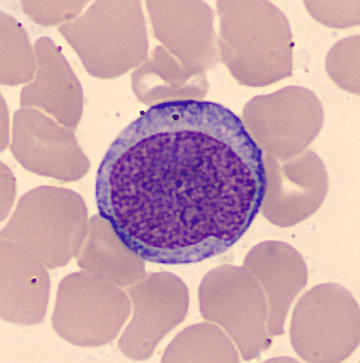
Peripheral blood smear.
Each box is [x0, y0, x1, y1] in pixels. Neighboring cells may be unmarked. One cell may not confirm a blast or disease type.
Monoblast: [92, 97, 269, 267]